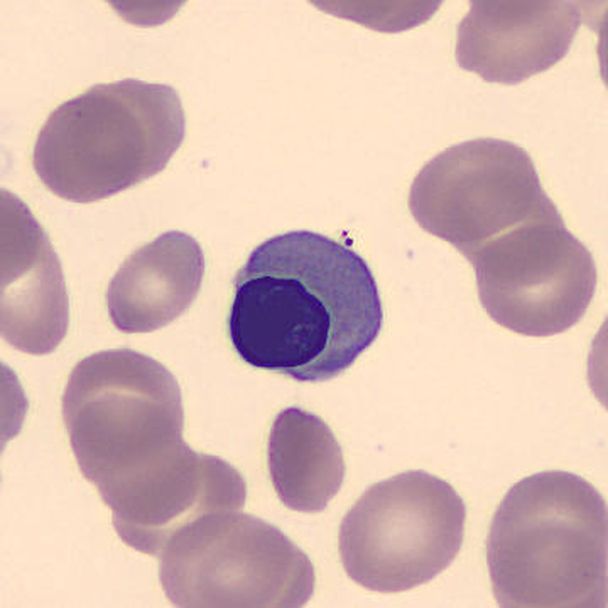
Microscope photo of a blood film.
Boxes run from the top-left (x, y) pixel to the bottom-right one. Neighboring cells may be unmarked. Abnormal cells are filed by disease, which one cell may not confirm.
Erythroblast: (225, 225) to (387, 386)